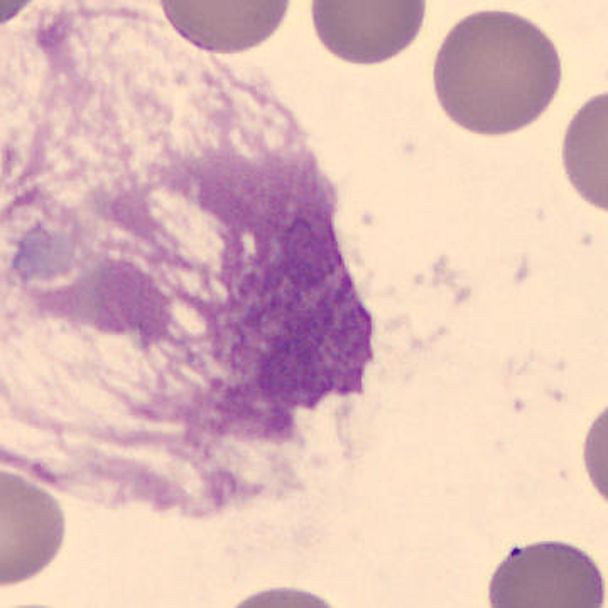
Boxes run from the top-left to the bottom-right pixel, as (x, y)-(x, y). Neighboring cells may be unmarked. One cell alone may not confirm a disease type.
Peripheral blood smear.
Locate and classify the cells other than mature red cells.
Lysed cell: (12, 16)-(367, 526)